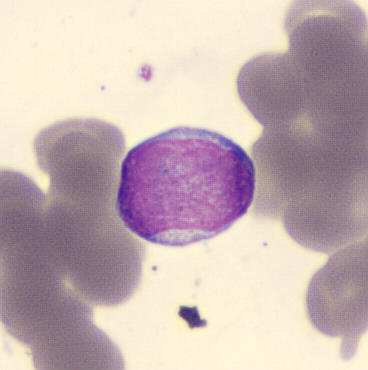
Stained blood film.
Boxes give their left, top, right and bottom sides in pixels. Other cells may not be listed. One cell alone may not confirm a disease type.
left=116, top=122, right=257, bottom=248: undifferentiated blast